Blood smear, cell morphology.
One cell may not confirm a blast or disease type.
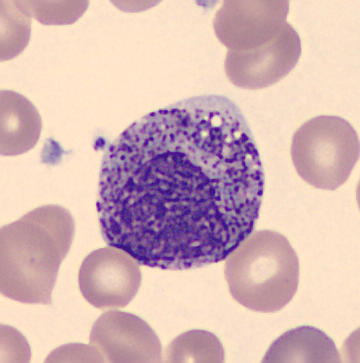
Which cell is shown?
This is a myelocyte.